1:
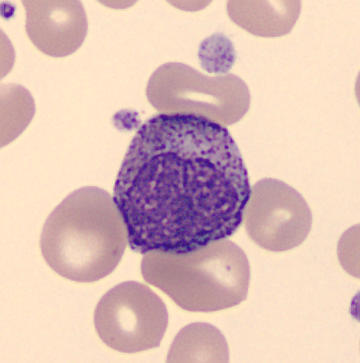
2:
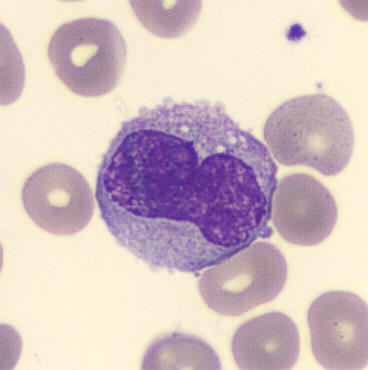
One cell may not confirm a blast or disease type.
Separate pictures from peripheral blood smears.
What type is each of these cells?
1: promyelocyte
2: monocyte